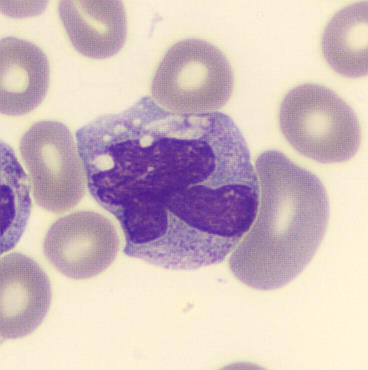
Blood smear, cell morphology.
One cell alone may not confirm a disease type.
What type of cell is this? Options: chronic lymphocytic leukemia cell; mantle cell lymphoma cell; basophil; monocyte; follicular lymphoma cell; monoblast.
Monocyte.